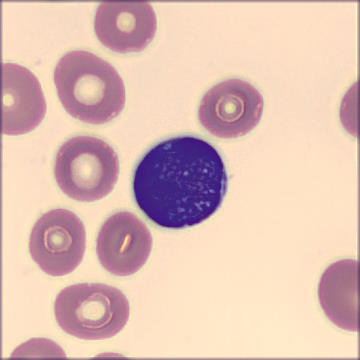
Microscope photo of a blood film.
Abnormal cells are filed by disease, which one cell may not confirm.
Lymphoblast.